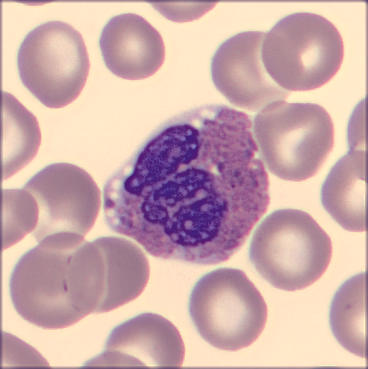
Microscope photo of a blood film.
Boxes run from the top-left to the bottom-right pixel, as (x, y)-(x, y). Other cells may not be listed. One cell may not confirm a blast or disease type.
Eosinophil: (103, 103)-(270, 267)